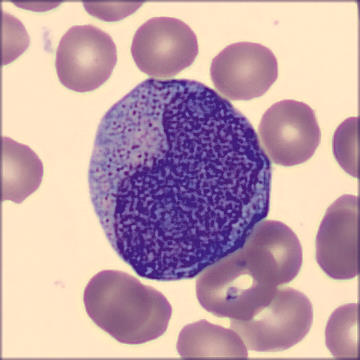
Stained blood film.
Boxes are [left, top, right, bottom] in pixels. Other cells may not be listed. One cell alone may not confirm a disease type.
Acute promyelocytic leukemia (AML-M3) cell: [85, 74, 270, 282]